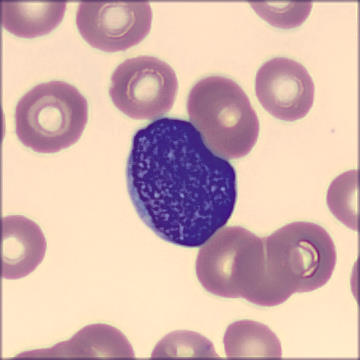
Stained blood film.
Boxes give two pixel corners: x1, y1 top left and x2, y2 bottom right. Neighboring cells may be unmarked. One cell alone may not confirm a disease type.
Undifferentiated blast: x1=124 y1=116 x2=238 y2=247